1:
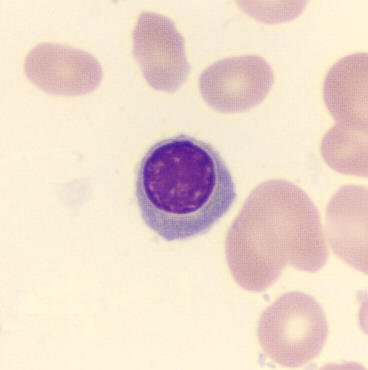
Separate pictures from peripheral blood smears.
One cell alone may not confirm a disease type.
Erythroblast.
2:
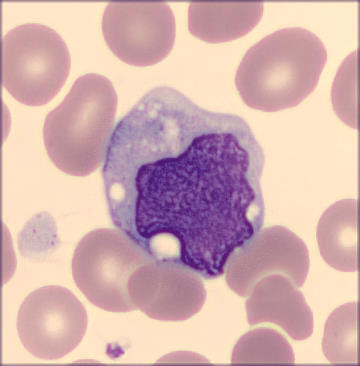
Monocyte.